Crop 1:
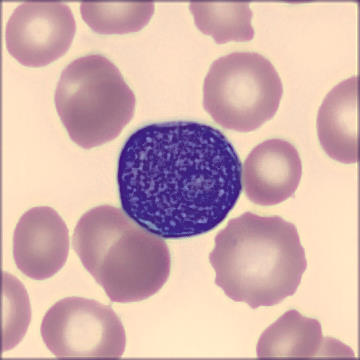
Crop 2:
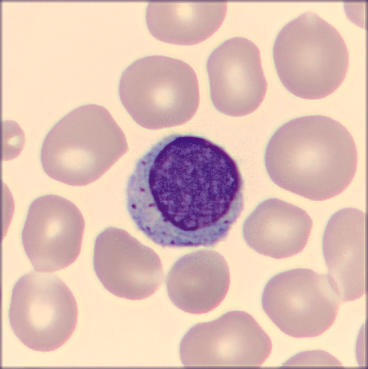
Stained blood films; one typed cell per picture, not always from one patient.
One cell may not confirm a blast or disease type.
Crop 1: undifferentiated blast
Crop 2: large granular lymphocyte